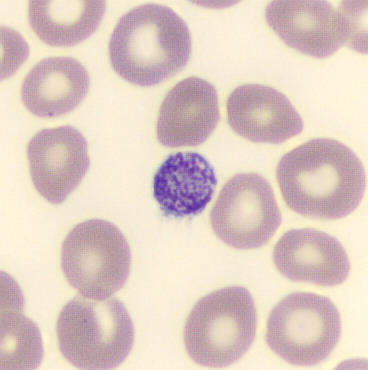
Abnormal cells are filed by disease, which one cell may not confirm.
Stained blood film.
This is a giant platelet.